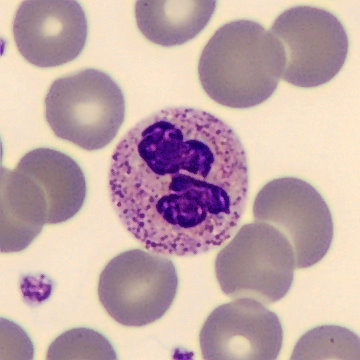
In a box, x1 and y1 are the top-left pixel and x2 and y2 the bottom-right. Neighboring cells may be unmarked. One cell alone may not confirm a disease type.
Blood smear, cell morphology.
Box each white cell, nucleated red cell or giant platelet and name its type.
Neutrophil: x1=105 y1=105 x2=250 y2=258